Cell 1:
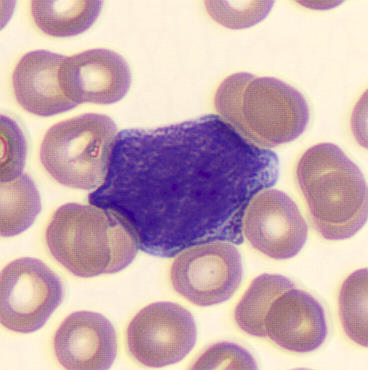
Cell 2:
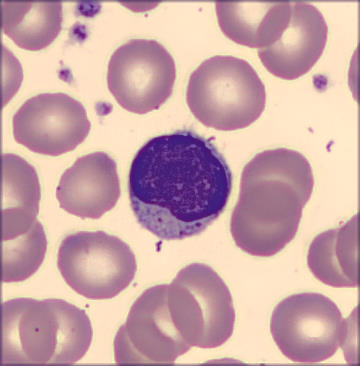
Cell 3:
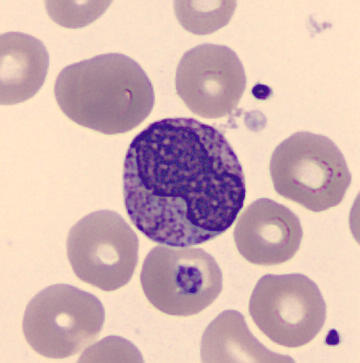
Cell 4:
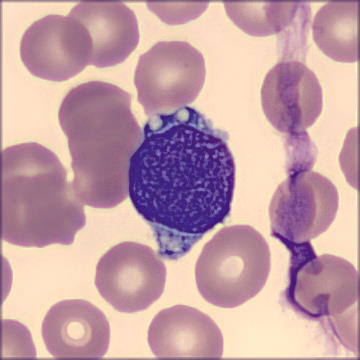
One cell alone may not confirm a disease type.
Stained blood films; one typed cell per picture, not always from one patient.
Cell 1: myeloblast
Cell 2: large granular lymphocyte
Cell 3: metamyelocyte
Cell 4: lymphoblast